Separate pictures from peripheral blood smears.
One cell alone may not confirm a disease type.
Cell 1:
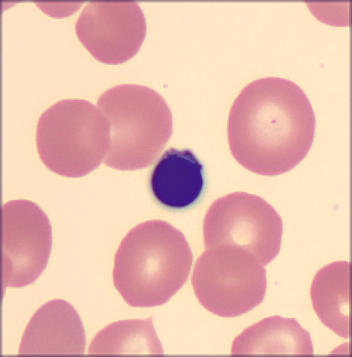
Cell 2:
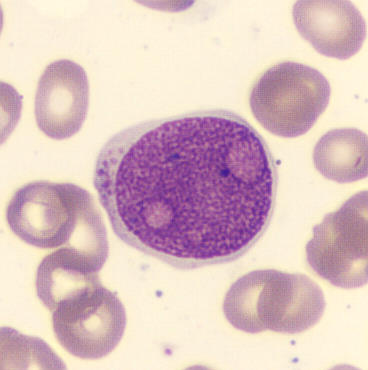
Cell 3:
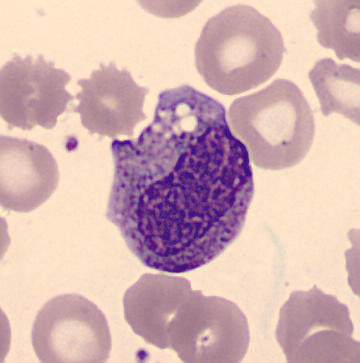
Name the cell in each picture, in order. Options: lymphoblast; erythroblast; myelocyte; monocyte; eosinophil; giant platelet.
Cell 1: erythroblast
Cell 2: lymphoblast
Cell 3: myelocyte